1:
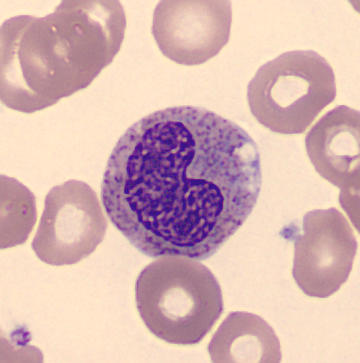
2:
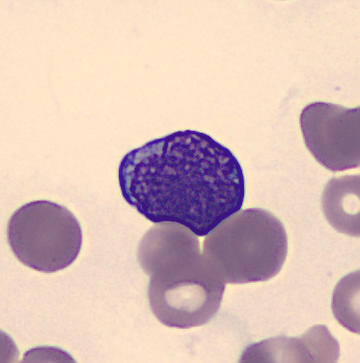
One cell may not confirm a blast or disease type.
Cells from blood smears; they may come from different patients.
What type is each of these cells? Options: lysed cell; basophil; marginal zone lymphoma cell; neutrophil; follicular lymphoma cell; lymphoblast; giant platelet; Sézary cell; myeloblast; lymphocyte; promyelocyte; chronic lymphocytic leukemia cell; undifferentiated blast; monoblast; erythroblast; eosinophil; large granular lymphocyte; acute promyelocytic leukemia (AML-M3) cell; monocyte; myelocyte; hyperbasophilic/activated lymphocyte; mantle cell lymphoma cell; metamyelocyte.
1: metamyelocyte
2: lymphoblast